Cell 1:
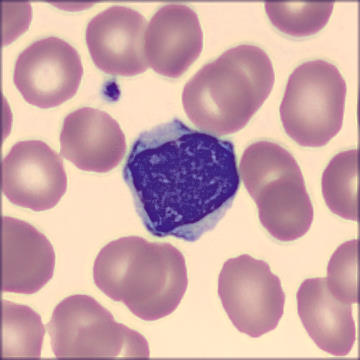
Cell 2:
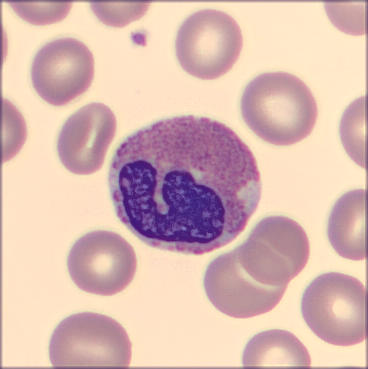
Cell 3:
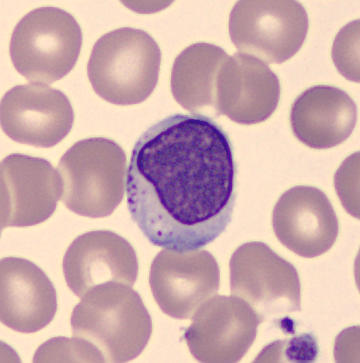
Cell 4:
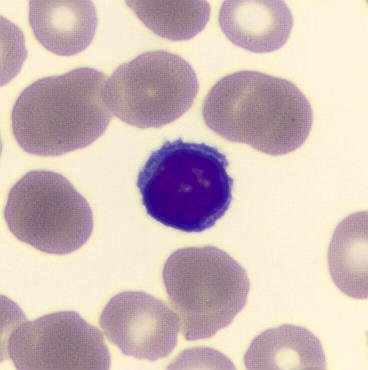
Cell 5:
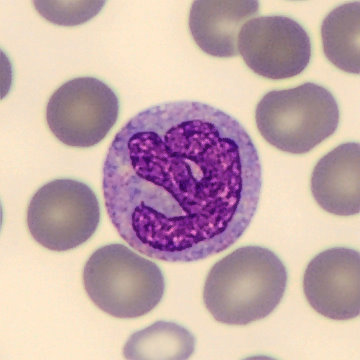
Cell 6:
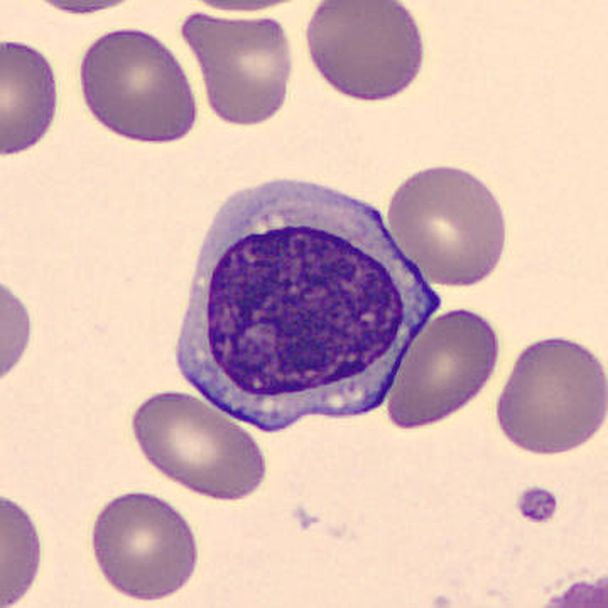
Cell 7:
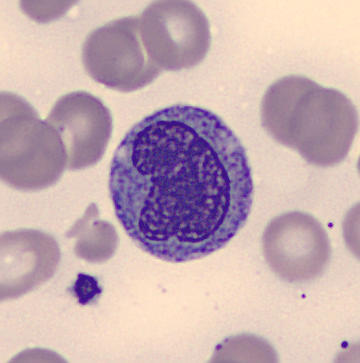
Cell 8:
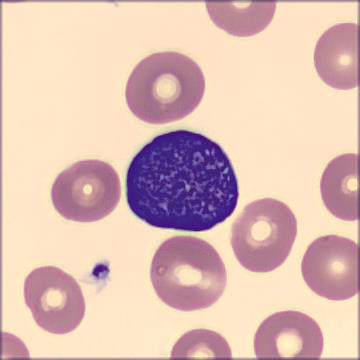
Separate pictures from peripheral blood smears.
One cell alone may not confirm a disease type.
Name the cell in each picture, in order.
Cell 1: chronic lymphocytic leukemia cell
Cell 2: eosinophil
Cell 3: large granular lymphocyte
Cell 4: lymphocyte
Cell 5: monocyte
Cell 6: marginal zone lymphoma cell
Cell 7: monoblast
Cell 8: lymphoblast